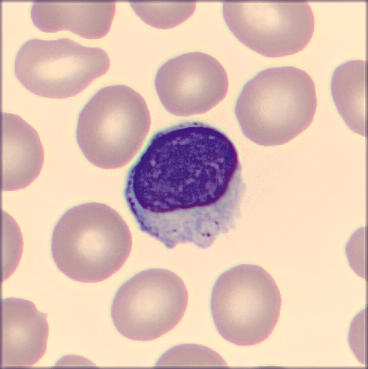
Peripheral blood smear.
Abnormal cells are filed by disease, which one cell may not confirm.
Large granular lymphocyte.